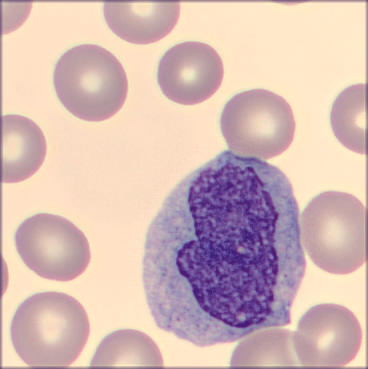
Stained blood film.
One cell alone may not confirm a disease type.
Classified as a monocyte.